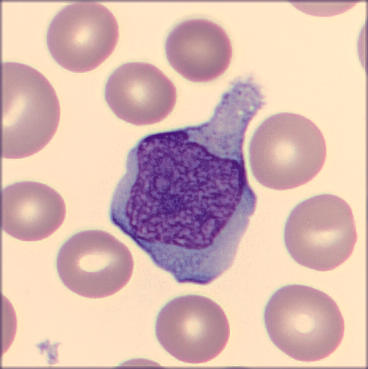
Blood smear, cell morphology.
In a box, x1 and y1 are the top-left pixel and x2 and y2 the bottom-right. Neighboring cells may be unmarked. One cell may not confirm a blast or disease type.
x1=106 y1=107 x2=258 y2=288: hyperbasophilic/activated lymphocyte